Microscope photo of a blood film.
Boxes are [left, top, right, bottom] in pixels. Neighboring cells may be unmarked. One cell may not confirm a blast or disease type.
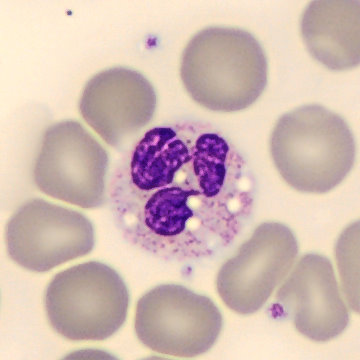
[107, 116, 255, 265]: neutrophil